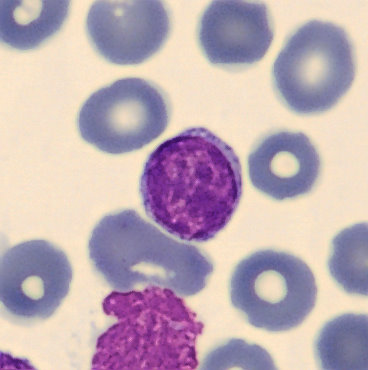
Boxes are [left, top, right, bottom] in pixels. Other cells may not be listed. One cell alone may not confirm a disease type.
Microscope photo of a blood film.
Chronic lymphocytic leukemia cell: [0, 348, 56, 369]
Chronic lymphocytic leukemia cell: [138, 124, 245, 242]